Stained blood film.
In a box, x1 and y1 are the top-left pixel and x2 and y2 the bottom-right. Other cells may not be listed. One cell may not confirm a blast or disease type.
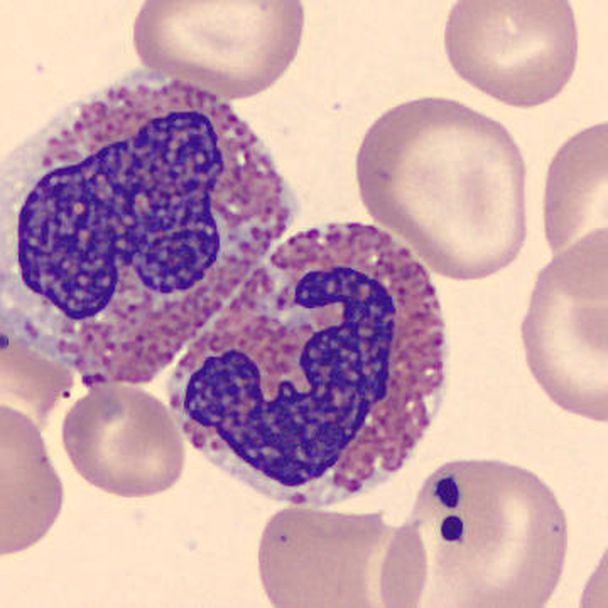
Eosinophil: x1=5 y1=71 x2=292 y2=381
Eosinophil: x1=167 y1=221 x2=453 y2=509